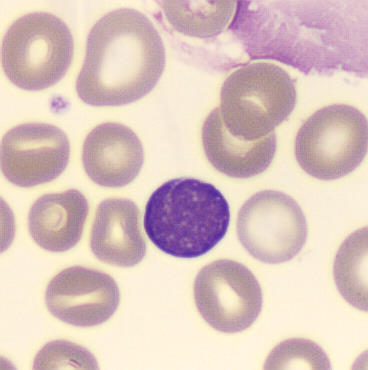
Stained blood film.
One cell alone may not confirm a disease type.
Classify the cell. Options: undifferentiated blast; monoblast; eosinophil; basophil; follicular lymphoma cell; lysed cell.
This is a follicular lymphoma cell.